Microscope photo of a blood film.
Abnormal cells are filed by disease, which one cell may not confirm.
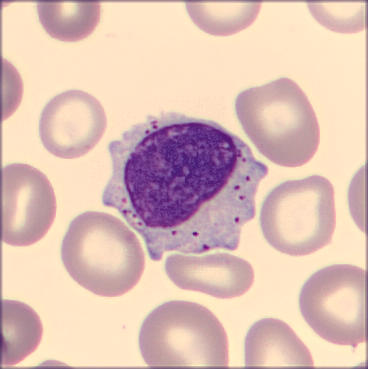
Classified as a large granular lymphocyte.